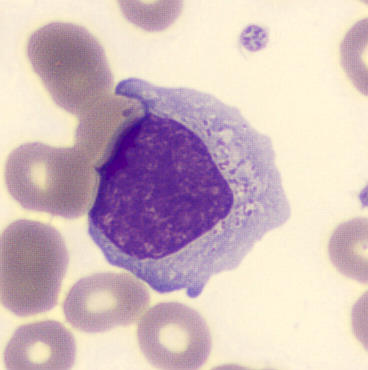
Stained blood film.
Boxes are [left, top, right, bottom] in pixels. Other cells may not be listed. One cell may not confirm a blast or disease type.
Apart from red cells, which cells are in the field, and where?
Hyperbasophilic/activated lymphocyte: [84, 78, 288, 298]